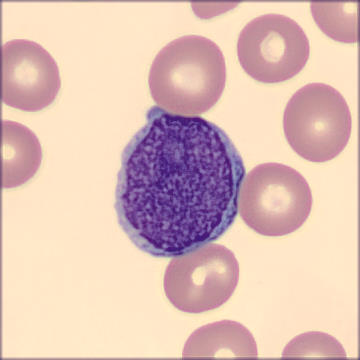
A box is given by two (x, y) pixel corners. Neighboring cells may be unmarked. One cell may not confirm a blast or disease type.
Peripheral blood smear.
Undifferentiated blast: (111, 106)-(246, 259)